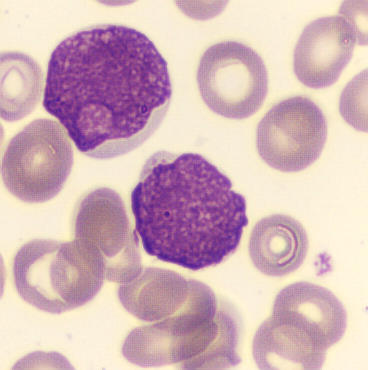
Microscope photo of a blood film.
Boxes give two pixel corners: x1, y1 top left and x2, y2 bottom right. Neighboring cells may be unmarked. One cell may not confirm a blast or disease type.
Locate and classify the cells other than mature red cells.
Lymphoblast: x1=41 y1=20 x2=176 y2=161
Lymphoblast: x1=129 y1=147 x2=249 y2=273